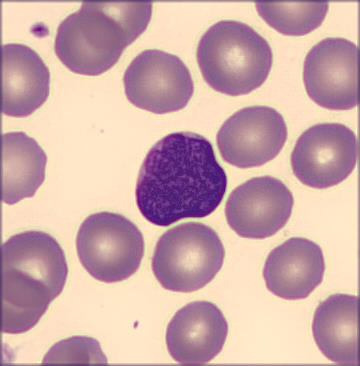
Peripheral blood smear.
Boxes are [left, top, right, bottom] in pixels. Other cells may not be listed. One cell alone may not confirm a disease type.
Follicular lymphoma cell: [134, 129, 226, 226]